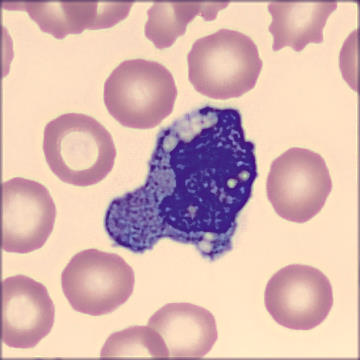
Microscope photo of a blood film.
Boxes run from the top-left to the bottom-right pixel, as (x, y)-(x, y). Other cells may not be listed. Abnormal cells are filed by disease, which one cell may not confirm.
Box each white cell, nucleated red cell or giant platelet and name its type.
Monocyte: (106, 103)-(259, 261)